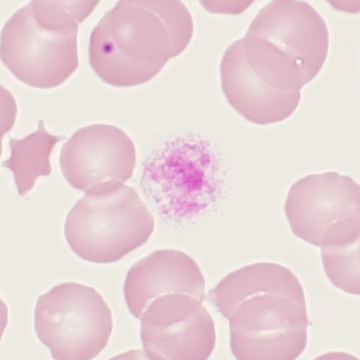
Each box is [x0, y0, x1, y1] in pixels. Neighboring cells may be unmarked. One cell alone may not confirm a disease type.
Blood smear, cell morphology.
Giant platelet: [140, 131, 228, 226]